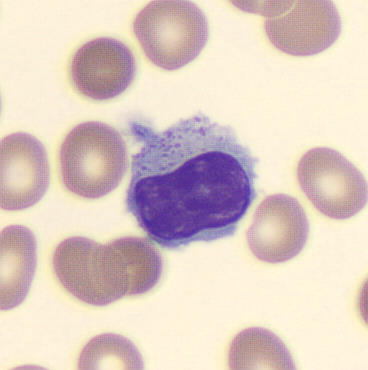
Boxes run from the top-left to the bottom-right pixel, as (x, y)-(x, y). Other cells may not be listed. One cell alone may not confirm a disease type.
Microscope photo of a blood film.
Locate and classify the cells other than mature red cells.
Large granular lymphocyte: (124, 112)-(260, 251)